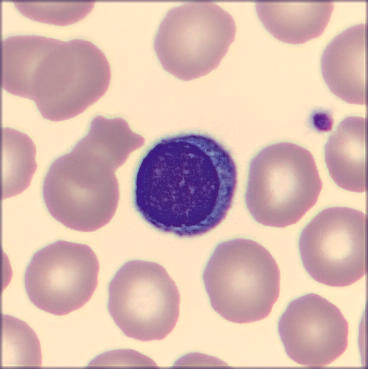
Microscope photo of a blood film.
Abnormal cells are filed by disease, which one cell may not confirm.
This is a lymphocyte.